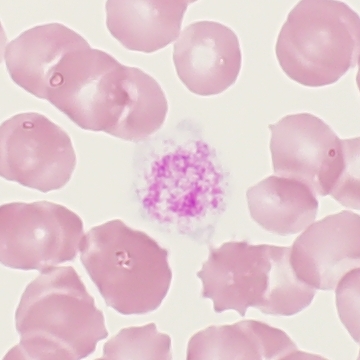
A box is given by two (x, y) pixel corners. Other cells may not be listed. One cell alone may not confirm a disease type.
Microscope photo of a blood film.
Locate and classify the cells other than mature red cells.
Giant platelet: (129, 117)-(232, 247)